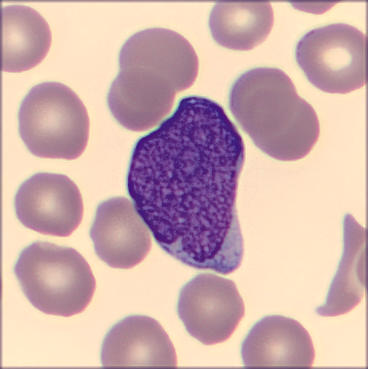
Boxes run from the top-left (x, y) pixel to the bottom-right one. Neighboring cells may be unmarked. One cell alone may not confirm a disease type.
Stained blood film.
Myeloblast: (124, 96) to (247, 274)